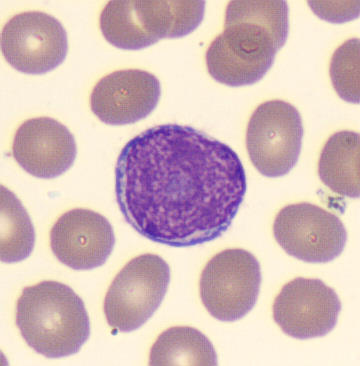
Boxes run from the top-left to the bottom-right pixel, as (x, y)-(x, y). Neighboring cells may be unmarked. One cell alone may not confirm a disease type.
Microscope photo of a blood film.
(109, 118)-(248, 249): mantle cell lymphoma cell